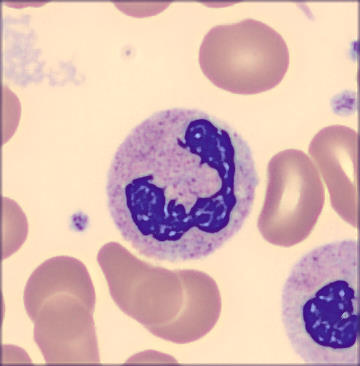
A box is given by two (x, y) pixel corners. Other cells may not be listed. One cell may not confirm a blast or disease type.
Microscope photo of a blood film.
Neutrophil: (104, 105)-(258, 265)
Neutrophil: (277, 239)-(358, 363)